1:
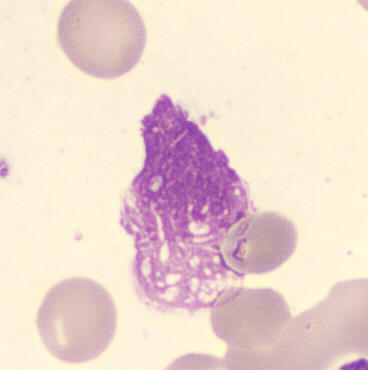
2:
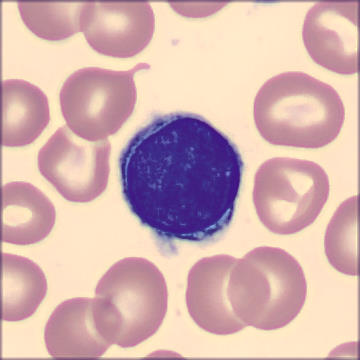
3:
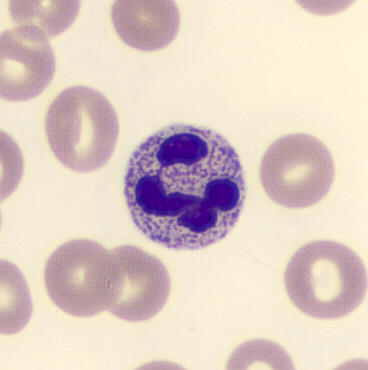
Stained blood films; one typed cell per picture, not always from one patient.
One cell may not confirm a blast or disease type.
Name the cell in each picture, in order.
1: lysed cell
2: Sézary cell
3: neutrophil